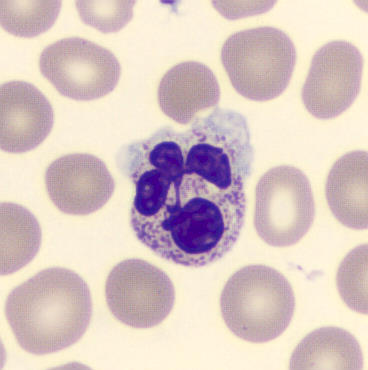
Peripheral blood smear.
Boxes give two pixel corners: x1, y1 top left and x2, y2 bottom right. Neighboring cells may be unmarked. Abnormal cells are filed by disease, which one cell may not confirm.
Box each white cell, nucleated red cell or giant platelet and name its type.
Neutrophil: x1=122 y1=112 x2=256 y2=271